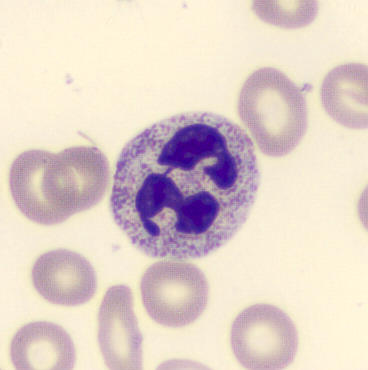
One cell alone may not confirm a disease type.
Stained blood film.
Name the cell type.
The cell is a neutrophil.